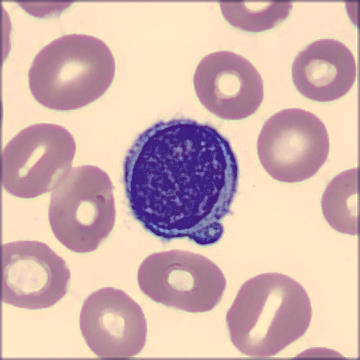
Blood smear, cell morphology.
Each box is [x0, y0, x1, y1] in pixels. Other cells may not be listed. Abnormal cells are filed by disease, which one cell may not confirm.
Mantle cell lymphoma cell: [122, 115, 241, 244]